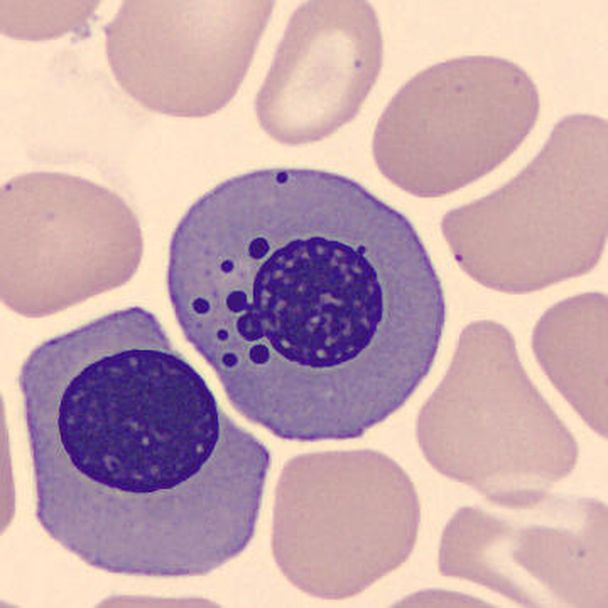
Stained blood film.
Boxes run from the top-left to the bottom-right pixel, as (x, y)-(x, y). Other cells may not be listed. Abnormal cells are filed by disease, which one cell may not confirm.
(17, 304)-(269, 580): erythroblast
(165, 165)-(449, 446): erythroblast